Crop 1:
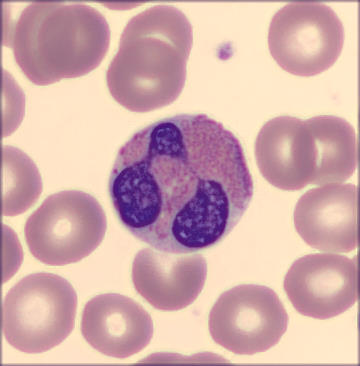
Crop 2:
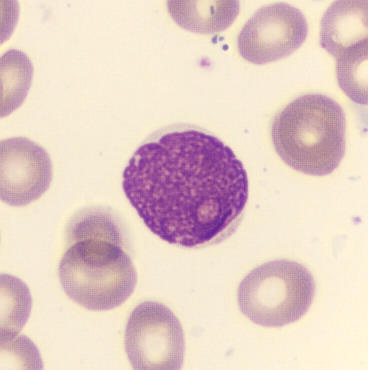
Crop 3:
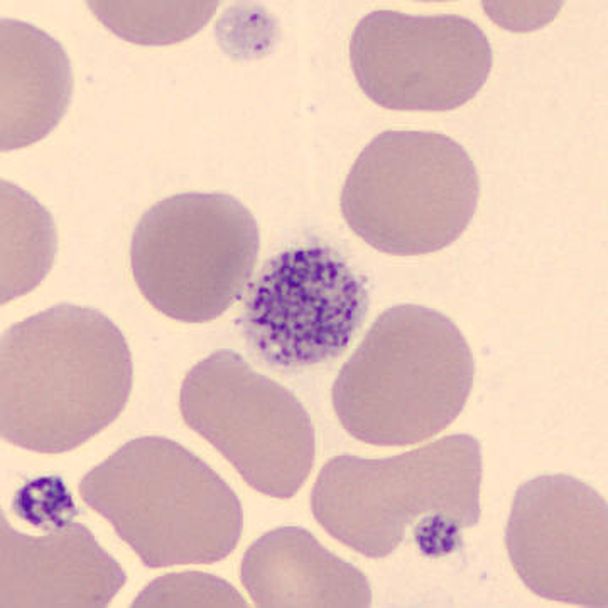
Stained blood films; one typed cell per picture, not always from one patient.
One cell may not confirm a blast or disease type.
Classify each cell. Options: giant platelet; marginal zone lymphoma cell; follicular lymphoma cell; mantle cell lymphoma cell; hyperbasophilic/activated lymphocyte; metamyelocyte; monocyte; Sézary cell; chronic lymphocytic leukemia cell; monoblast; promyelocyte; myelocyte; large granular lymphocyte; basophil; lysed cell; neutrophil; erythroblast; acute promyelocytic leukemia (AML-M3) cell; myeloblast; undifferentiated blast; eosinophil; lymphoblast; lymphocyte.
Crop 1: eosinophil
Crop 2: lymphoblast
Crop 3: giant platelet